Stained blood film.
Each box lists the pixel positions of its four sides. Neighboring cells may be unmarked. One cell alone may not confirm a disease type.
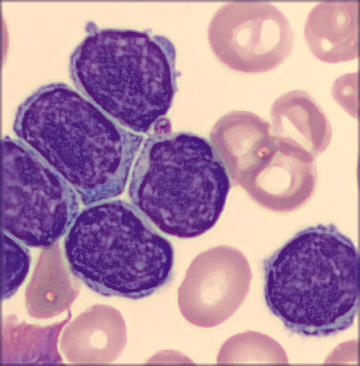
Chronic lymphocytic leukemia cell: left=1, top=127, right=80, bottom=262
Chronic lymphocytic leukemia cell: left=64, top=199, right=173, bottom=300
Chronic lymphocytic leukemia cell: left=68, top=24, right=179, bottom=132
Chronic lymphocytic leukemia cell: left=127, top=120, right=229, bottom=238
Chronic lymphocytic leukemia cell: left=260, top=223, right=358, bottom=338
5 cells are marked: chronic lymphocytic leukemia cell (5).